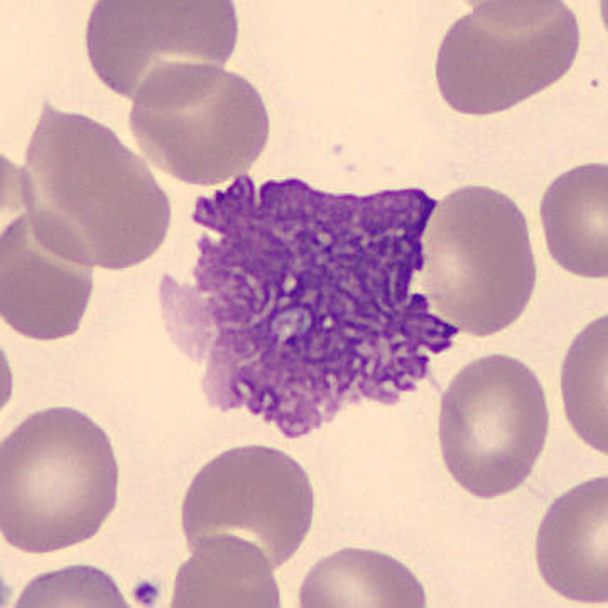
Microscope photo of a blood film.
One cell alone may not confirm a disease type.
This is a lysed cell.